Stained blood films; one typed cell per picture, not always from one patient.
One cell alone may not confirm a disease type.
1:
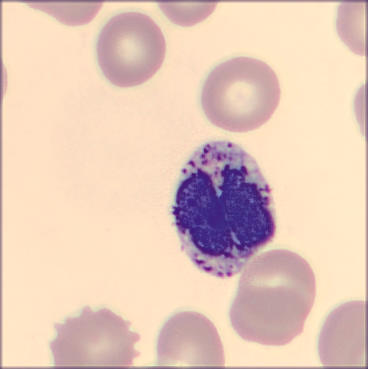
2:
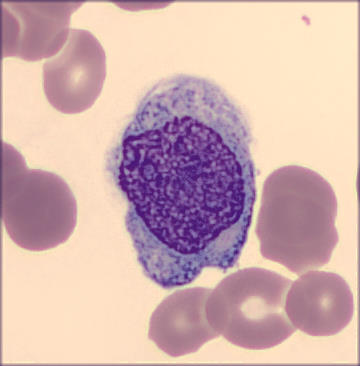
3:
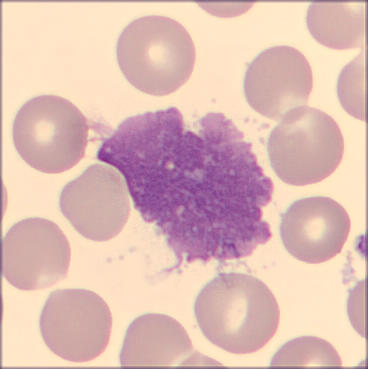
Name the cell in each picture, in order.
1: basophil
2: monocyte
3: lysed cell